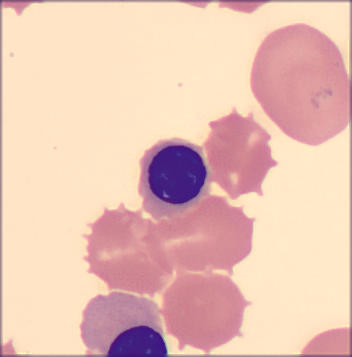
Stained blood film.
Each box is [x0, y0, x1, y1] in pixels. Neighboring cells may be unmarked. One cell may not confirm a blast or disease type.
[77, 291, 169, 356]: erythroblast
[135, 136, 211, 219]: erythroblast